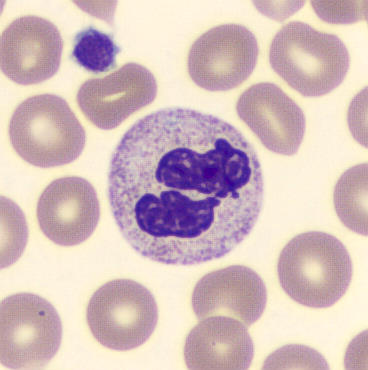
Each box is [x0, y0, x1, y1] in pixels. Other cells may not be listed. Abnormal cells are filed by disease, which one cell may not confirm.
Stained blood film.
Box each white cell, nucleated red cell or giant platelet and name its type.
Neutrophil: [104, 106, 267, 268]